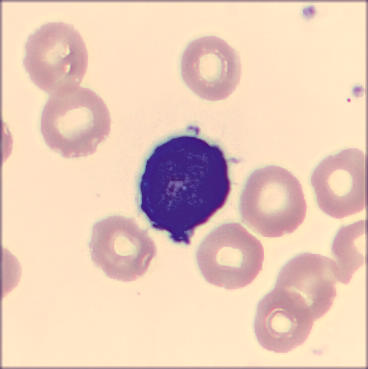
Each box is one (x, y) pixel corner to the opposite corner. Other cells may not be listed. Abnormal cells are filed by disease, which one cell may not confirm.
Microscope photo of a blood film.
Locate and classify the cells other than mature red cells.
Lymphoblast: (135, 128) to (230, 245)